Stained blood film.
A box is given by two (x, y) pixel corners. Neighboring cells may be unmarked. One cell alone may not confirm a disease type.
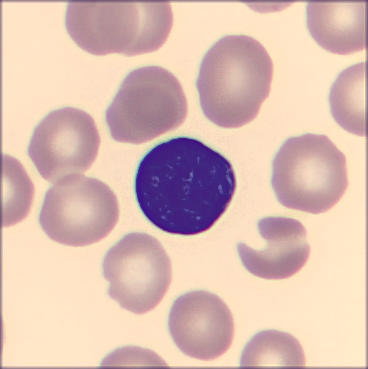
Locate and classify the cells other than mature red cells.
Lymphocyte: (131, 134)-(237, 236)